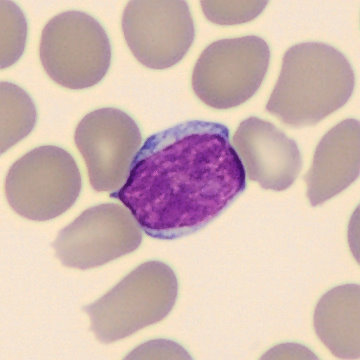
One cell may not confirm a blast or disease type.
Stained blood film.
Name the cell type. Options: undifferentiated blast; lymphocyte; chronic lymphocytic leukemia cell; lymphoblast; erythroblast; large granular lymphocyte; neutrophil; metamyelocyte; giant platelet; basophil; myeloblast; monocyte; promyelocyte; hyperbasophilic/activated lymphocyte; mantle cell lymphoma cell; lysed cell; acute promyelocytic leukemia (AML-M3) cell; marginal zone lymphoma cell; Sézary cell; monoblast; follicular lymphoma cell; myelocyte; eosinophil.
The cell is a chronic lymphocytic leukemia cell.